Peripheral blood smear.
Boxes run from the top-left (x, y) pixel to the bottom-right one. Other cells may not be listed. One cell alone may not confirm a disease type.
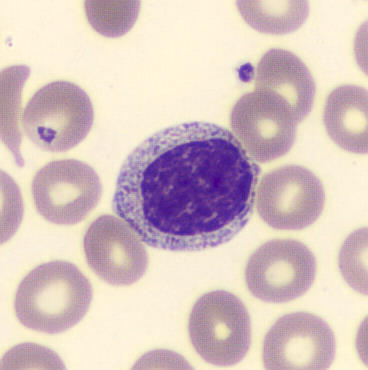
Myelocyte: (111, 118) to (261, 256)